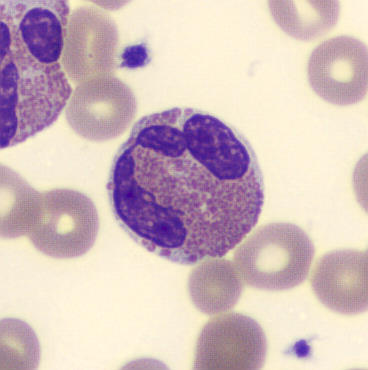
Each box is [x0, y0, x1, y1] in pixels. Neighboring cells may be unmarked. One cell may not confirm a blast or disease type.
Stained blood film.
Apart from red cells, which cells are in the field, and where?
Eosinophil: [105, 105, 266, 266]